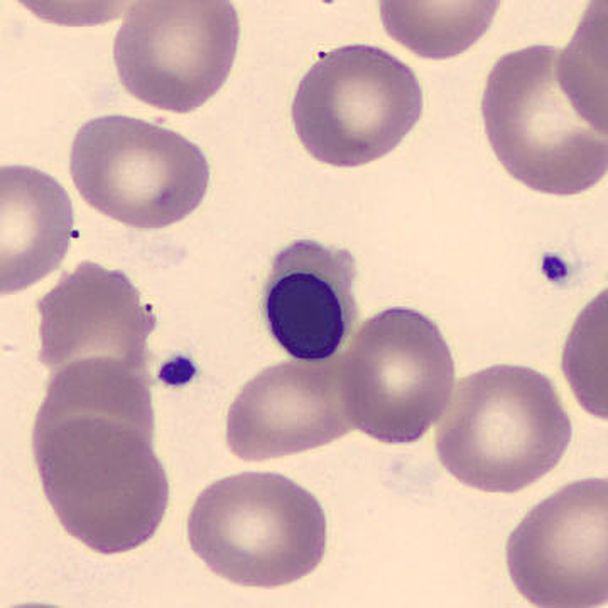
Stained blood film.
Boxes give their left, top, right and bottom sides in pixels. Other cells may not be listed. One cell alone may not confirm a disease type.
Erythroblast: left=260, top=239, right=363, bottom=363